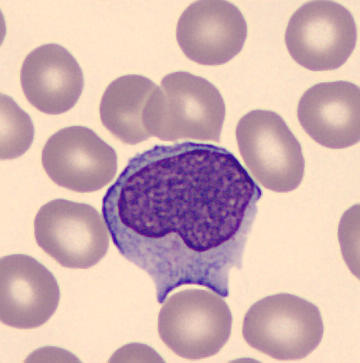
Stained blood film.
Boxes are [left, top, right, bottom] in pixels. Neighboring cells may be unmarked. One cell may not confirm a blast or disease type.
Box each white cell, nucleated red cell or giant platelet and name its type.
Hyperbasophilic/activated lymphocyte: [98, 139, 261, 306]